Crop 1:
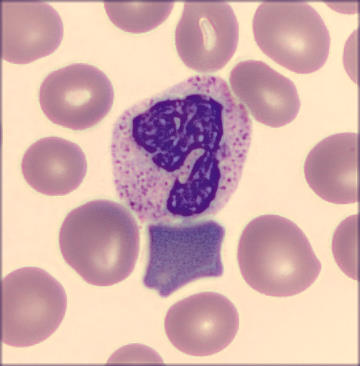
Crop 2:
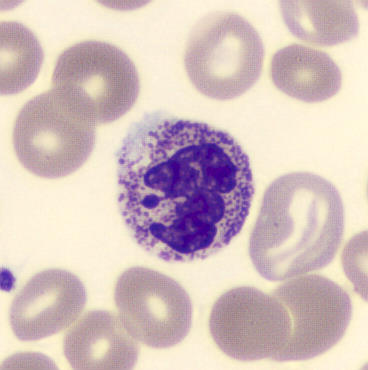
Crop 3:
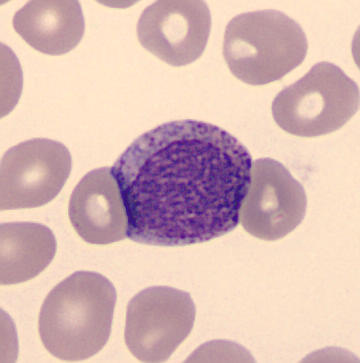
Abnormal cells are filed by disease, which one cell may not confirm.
Cells from blood smears; they may come from different patients.
Crop 1: neutrophil
Crop 2: neutrophil
Crop 3: myelocyte